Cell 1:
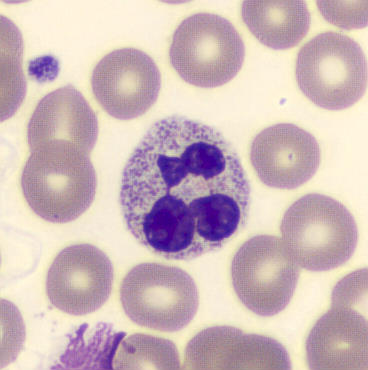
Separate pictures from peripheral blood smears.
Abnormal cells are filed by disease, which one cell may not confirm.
Neutrophil.
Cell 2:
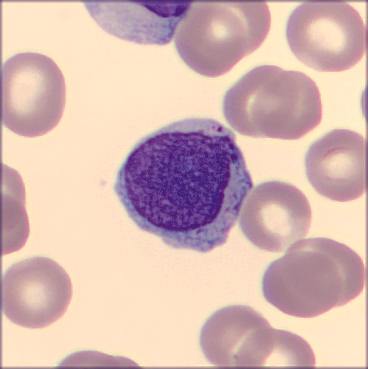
Myeloblast.
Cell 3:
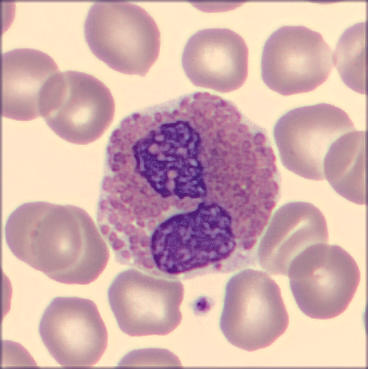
Eosinophil.
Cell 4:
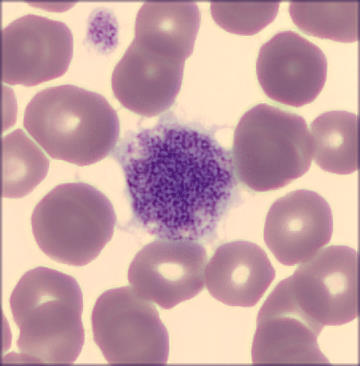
Giant platelet.
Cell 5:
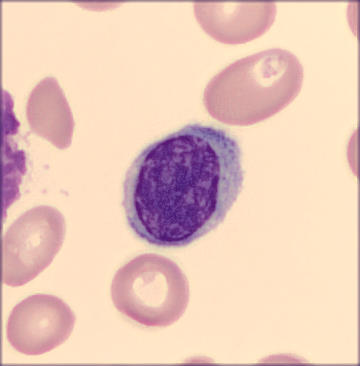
Chronic lymphocytic leukemia cell.
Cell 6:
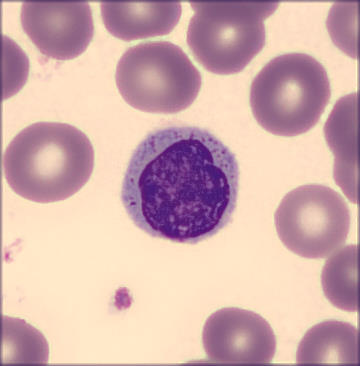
Large granular lymphocyte.
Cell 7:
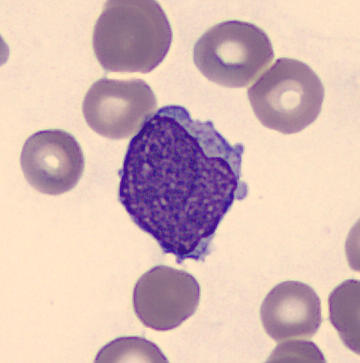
Lymphoblast.
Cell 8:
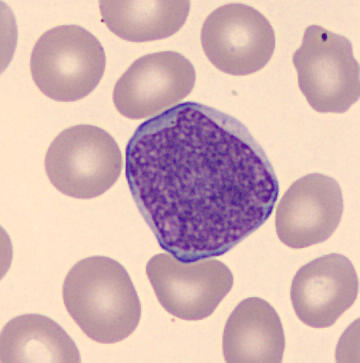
Mantle cell lymphoma cell.